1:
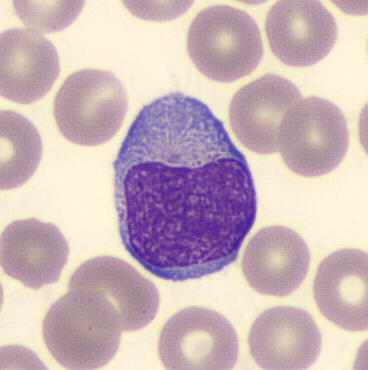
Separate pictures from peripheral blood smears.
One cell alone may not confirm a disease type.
Hyperbasophilic/activated lymphocyte.
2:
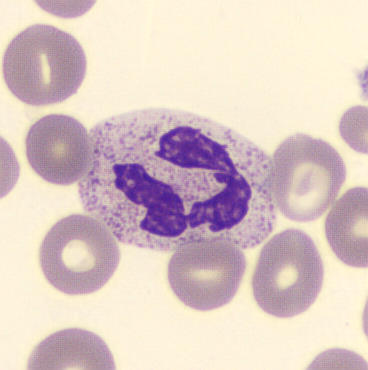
Neutrophil.
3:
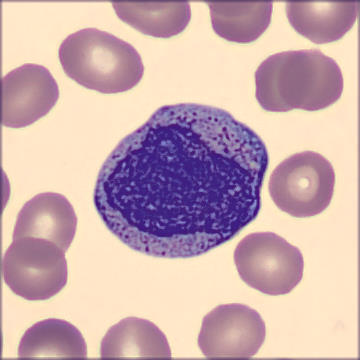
Acute promyelocytic leukemia (AML-M3) cell.